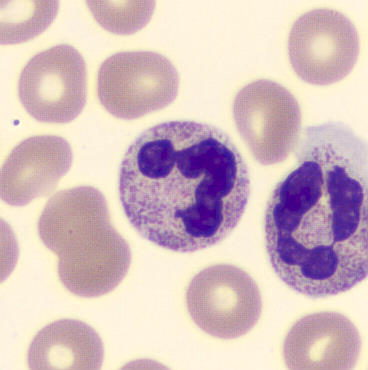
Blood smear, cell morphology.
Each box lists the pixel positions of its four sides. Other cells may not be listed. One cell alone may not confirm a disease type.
Neutrophil: left=100, top=116, right=245, bottom=278